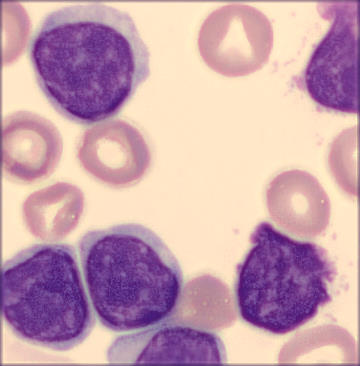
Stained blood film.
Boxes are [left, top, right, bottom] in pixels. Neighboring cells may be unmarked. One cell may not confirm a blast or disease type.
[0, 241, 91, 352]: chronic lymphocytic leukemia cell
[32, 4, 148, 124]: chronic lymphocytic leukemia cell
[78, 221, 183, 332]: chronic lymphocytic leukemia cell
[102, 322, 230, 365]: chronic lymphocytic leukemia cell
4 cells are marked: chronic lymphocytic leukemia cell (4).